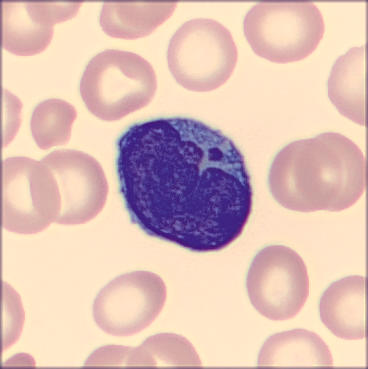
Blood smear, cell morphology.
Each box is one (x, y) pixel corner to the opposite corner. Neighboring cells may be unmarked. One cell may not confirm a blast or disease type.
Sézary cell: (112, 112) to (254, 253)